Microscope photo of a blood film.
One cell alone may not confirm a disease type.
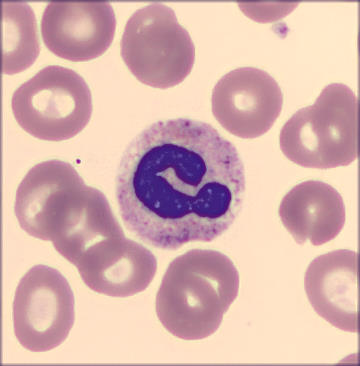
Neutrophil.